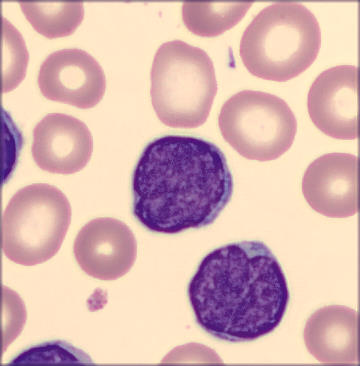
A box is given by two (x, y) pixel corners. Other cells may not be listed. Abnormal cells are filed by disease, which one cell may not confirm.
Blood smear, cell morphology.
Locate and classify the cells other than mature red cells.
Chronic lymphocytic leukemia cell: (0, 97)-(23, 199)
Chronic lymphocytic leukemia cell: (1, 337)-(107, 366)
Chronic lymphocytic leukemia cell: (128, 132)-(234, 235)
Chronic lymphocytic leukemia cell: (187, 238)-(290, 342)
4 cells are marked: chronic lymphocytic leukemia cell (4).